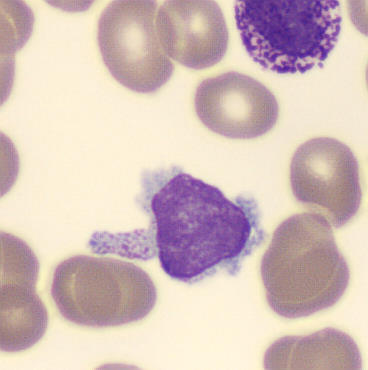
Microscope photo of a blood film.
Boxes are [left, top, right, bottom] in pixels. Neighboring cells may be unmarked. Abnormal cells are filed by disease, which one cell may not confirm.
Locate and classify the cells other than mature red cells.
Giant platelet: [85, 227, 160, 261]
Large granular lymphocyte: [140, 164, 263, 286]
Large granular lymphocyte: [231, 0, 347, 75]
3 cells are marked: large granular lymphocyte (2) and giant platelet (1).